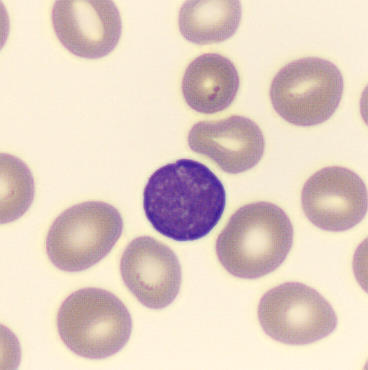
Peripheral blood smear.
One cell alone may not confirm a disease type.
The cell is a follicular lymphoma cell.